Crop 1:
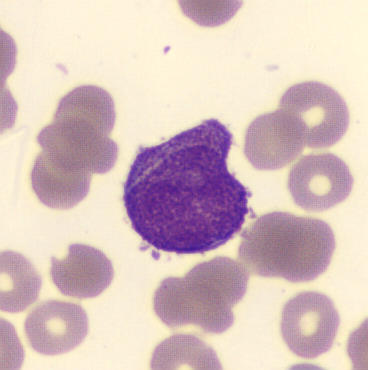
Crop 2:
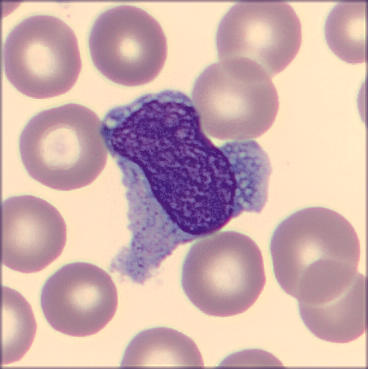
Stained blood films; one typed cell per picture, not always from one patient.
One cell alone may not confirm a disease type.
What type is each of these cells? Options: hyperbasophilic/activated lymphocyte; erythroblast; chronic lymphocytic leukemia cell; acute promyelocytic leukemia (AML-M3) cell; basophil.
Crop 1: acute promyelocytic leukemia (AML-M3) cell
Crop 2: hyperbasophilic/activated lymphocyte